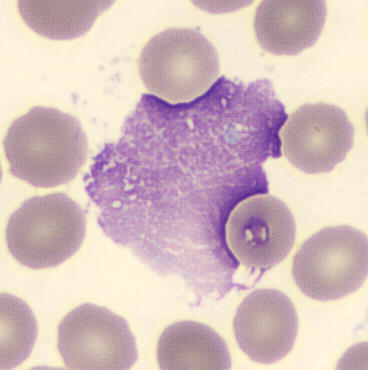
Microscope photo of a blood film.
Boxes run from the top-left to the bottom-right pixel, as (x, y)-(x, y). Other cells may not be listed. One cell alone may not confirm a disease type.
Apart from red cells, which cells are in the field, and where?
Lysed cell: (83, 72)-(290, 305)